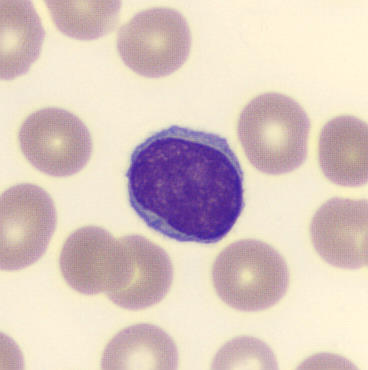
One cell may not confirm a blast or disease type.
Microscope photo of a blood film.
Cell type: marginal zone lymphoma cell.